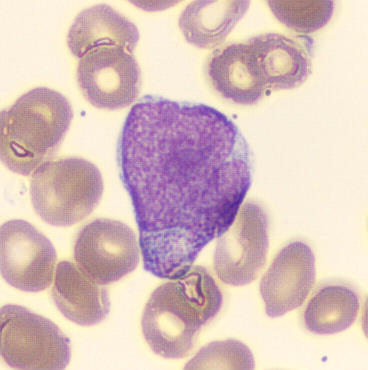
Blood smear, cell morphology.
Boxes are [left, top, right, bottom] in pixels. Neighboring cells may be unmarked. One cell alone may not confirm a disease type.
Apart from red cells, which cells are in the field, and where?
Acute promyelocytic leukemia (AML-M3) cell: [112, 89, 257, 279]